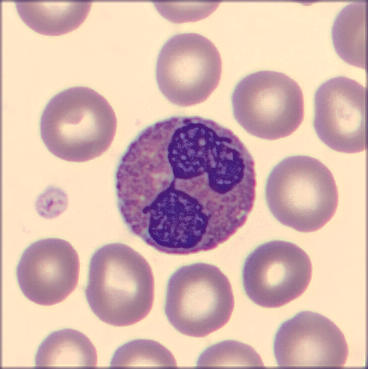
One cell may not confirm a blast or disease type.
Blood smear, cell morphology.
The cell is an eosinophil.